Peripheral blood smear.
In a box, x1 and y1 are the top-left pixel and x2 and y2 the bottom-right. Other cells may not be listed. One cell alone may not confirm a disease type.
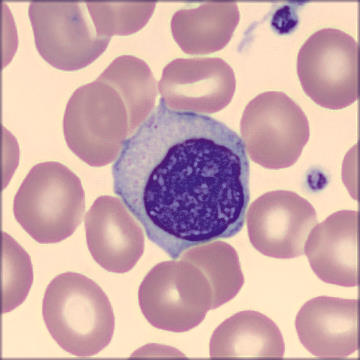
Large granular lymphocyte: x1=112 y1=111 x2=250 y2=258